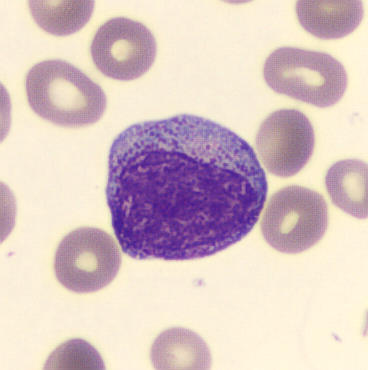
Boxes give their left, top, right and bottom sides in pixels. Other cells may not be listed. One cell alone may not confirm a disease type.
Microscope photo of a blood film.
Promyelocyte: left=102, top=110, right=270, bottom=263